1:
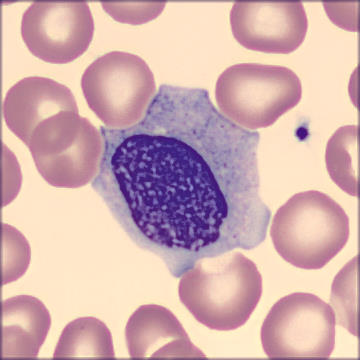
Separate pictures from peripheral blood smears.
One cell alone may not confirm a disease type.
Monocyte.
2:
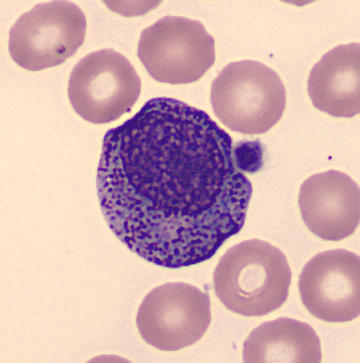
Promyelocyte.
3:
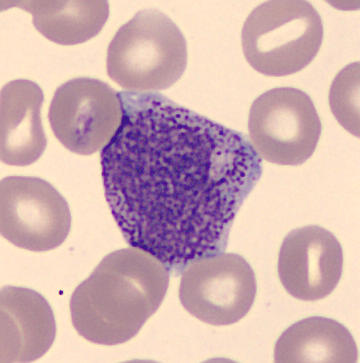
Promyelocyte.